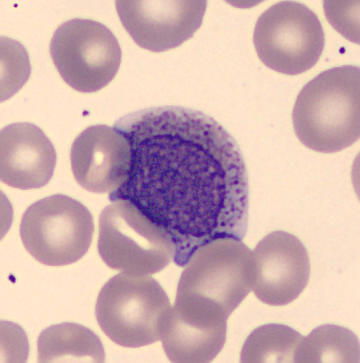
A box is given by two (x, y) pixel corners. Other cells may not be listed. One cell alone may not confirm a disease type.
Stained blood film.
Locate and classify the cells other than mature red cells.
Myelocyte: (105, 102)-(249, 266)